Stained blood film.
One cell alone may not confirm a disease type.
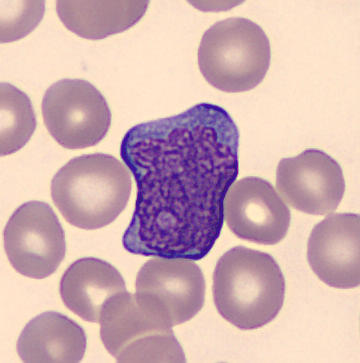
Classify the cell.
Lymphoblast.